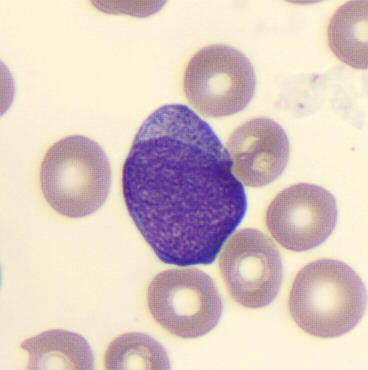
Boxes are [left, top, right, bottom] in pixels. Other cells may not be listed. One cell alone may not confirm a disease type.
Blood smear, cell morphology.
Myeloblast: [117, 102, 249, 269]